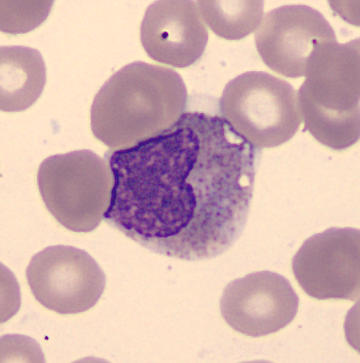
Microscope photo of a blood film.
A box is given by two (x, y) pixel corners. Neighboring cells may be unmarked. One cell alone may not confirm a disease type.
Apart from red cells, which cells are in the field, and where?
Metamyelocyte: (99, 109)-(257, 263)